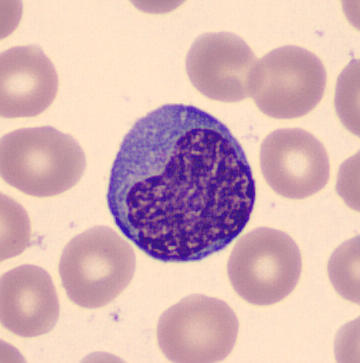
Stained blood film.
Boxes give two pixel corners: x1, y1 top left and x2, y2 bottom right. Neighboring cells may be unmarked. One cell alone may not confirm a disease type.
Hyperbasophilic/activated lymphocyte: x1=105 y1=103 x2=257 y2=264